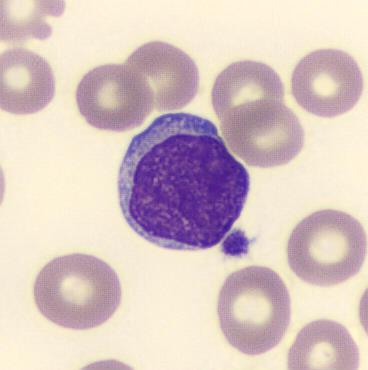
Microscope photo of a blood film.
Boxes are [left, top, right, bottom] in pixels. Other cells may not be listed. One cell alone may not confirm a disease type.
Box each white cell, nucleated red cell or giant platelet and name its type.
Undifferentiated blast: [116, 108, 249, 253]